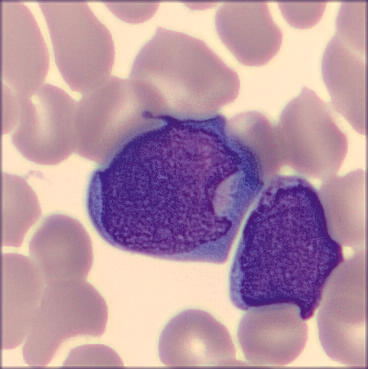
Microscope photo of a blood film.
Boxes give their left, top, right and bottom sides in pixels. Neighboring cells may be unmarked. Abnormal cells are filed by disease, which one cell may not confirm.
left=85, top=104, right=261, bottom=264: myeloblast
left=226, top=175, right=341, bottom=322: undifferentiated blast